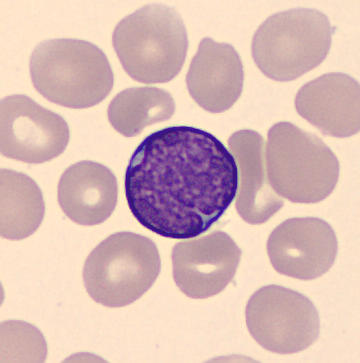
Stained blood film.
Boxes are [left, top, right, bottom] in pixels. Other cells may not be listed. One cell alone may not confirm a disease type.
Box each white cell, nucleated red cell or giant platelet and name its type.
Lymphoblast: [123, 123, 238, 240]